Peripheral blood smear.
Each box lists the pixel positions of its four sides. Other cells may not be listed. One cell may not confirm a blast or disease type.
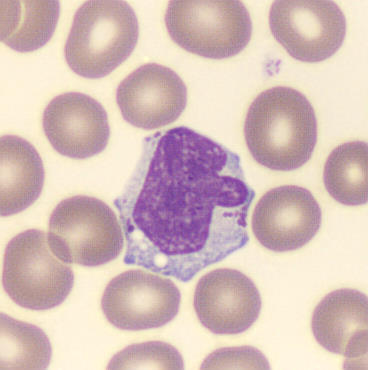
Large granular lymphocyte: left=114, top=121, right=258, bottom=287